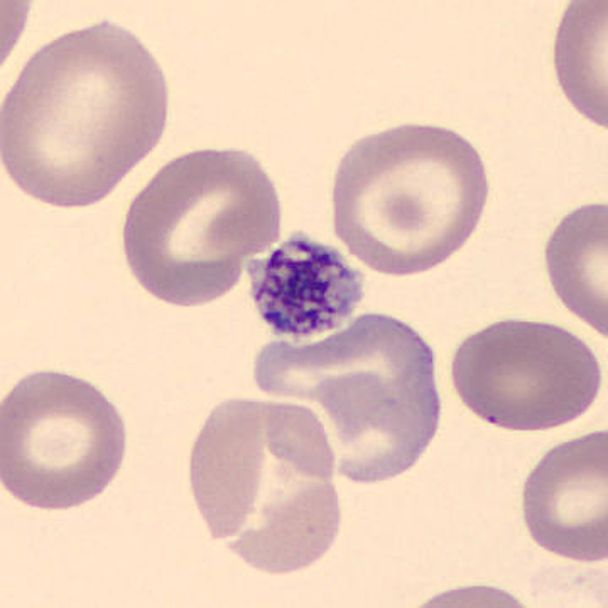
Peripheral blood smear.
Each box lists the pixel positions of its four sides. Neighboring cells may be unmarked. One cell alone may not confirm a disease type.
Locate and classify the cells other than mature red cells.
Giant platelet: left=234, top=228, right=370, bottom=340